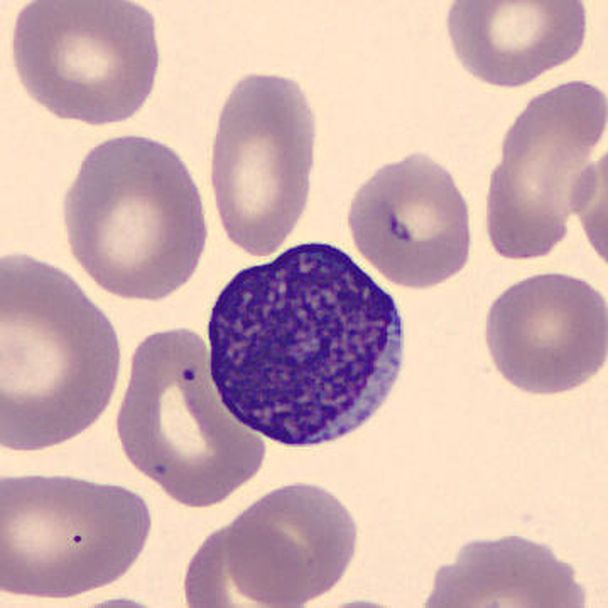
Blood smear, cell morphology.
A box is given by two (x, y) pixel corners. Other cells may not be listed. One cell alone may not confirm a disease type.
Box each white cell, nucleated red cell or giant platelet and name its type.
Myeloblast: (207, 239)-(409, 448)